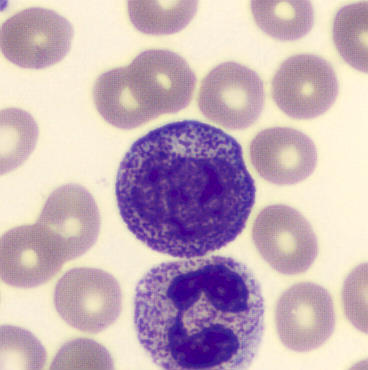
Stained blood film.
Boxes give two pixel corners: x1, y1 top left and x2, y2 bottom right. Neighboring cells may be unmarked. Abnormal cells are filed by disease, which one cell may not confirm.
Promyelocyte: x1=112 y1=117 x2=258 y2=261
Neutrophil: x1=128 y1=248 x2=268 y2=370